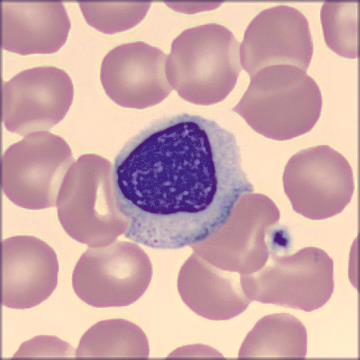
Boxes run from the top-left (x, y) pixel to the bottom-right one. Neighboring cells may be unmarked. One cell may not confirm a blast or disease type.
Microscope photo of a blood film.
(108, 114) to (251, 251): large granular lymphocyte